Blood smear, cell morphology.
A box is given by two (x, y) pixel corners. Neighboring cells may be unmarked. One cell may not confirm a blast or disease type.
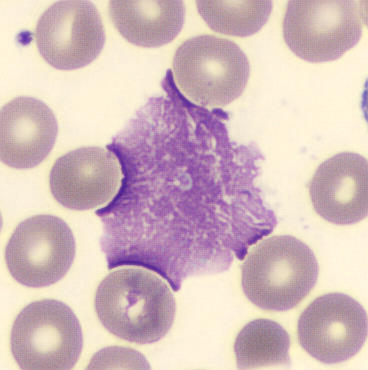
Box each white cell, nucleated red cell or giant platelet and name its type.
Lysed cell: (92, 71)-(274, 291)